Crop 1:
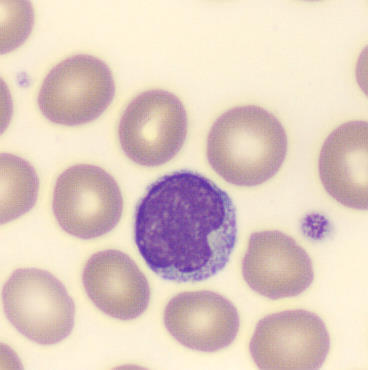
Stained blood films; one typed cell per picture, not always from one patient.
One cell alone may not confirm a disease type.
Large granular lymphocyte.
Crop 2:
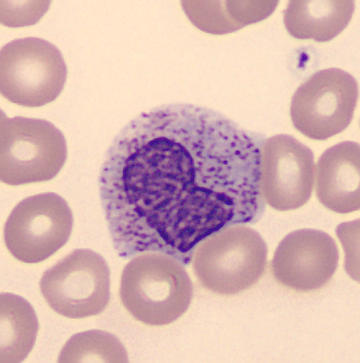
Metamyelocyte.
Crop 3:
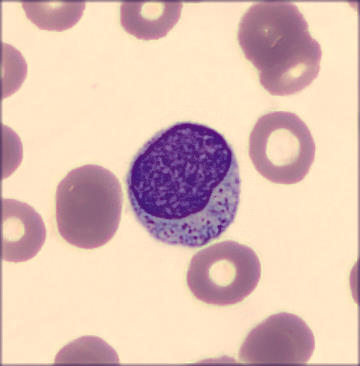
Large granular lymphocyte.
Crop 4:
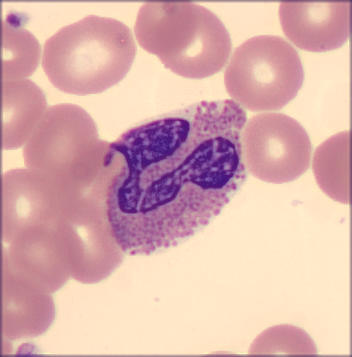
Eosinophil.
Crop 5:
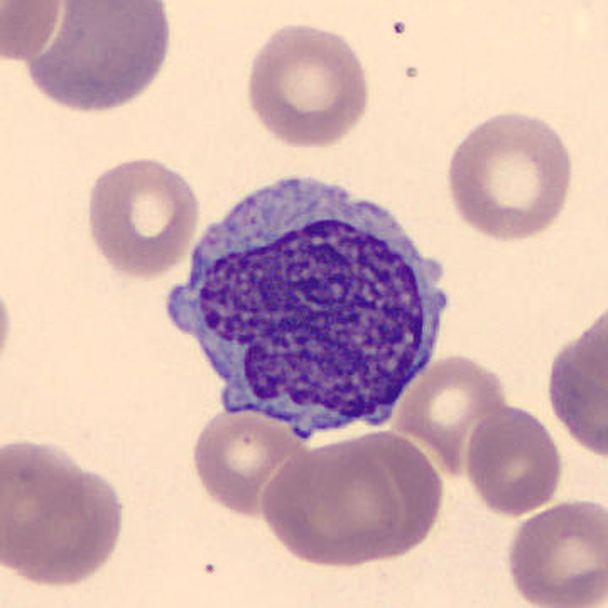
Monoblast.
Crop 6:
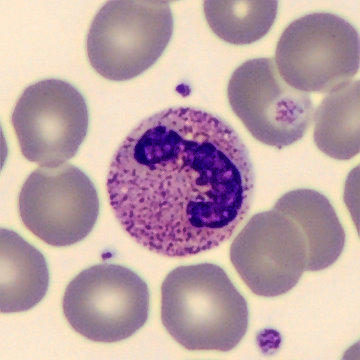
Neutrophil.
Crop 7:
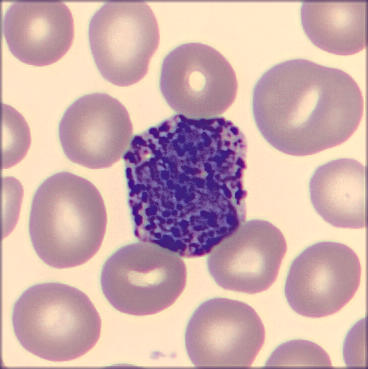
Basophil.
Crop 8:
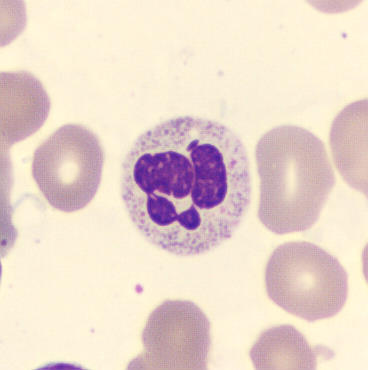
Neutrophil.